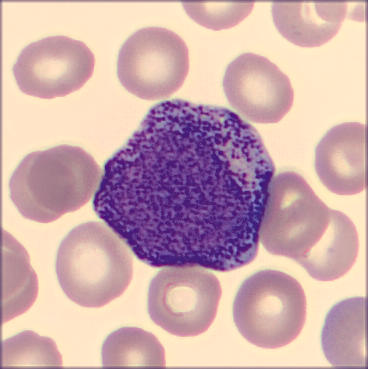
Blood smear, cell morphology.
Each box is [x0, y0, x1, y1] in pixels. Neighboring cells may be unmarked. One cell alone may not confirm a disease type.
Promyelocyte: [91, 99, 272, 273]